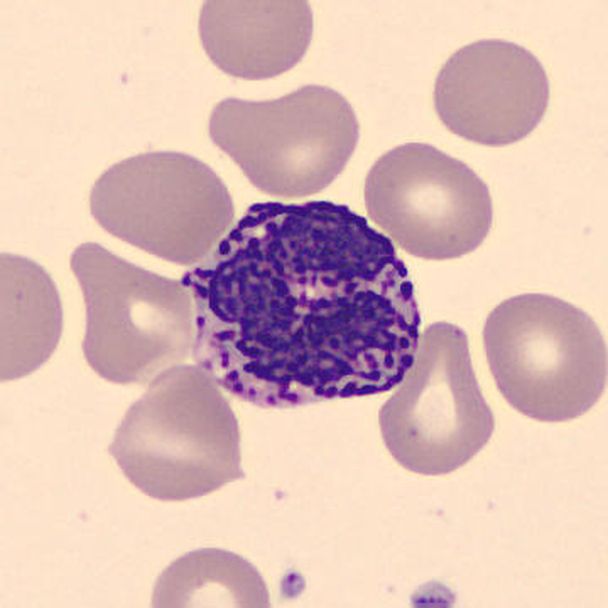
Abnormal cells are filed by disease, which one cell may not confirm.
Peripheral blood smear.
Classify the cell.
Basophil.